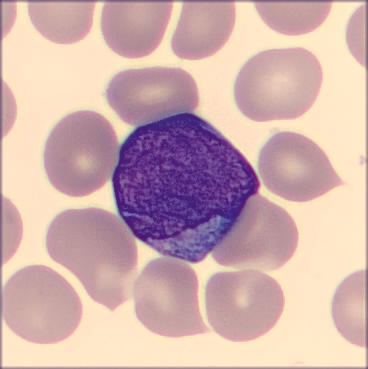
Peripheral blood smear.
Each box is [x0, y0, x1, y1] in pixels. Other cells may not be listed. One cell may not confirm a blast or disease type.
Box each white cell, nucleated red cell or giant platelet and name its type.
Myeloblast: [110, 112, 258, 263]